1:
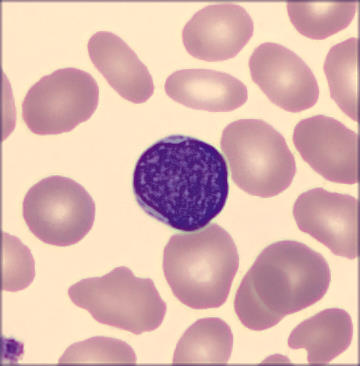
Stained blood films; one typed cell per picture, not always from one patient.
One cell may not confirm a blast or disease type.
Lymphoblast.
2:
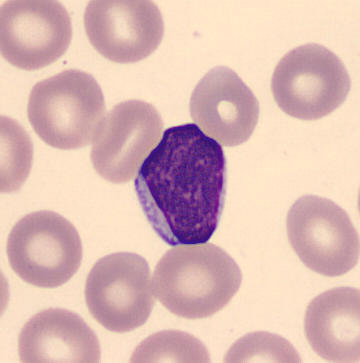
Chronic lymphocytic leukemia cell.
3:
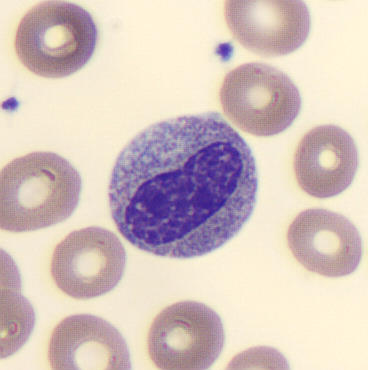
Metamyelocyte.